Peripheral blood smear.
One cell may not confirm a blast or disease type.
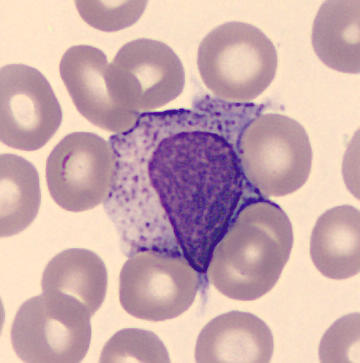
Cell type: myelocyte.